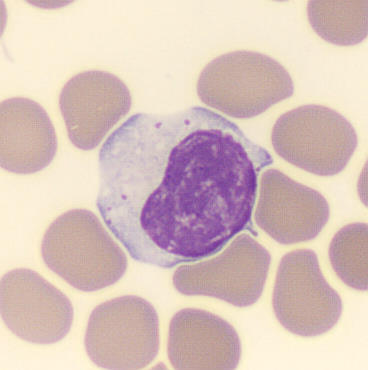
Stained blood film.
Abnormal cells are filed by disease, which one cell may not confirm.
Large granular lymphocyte.